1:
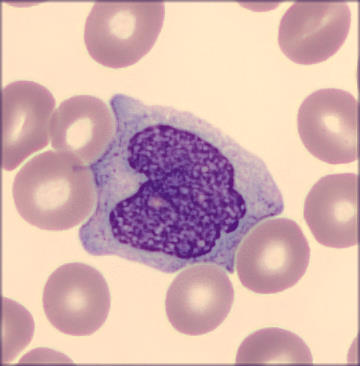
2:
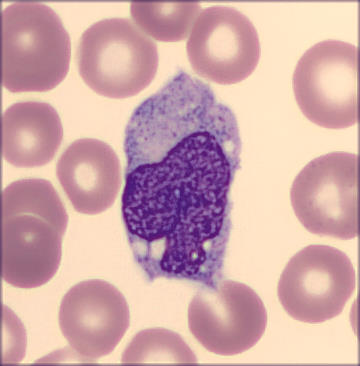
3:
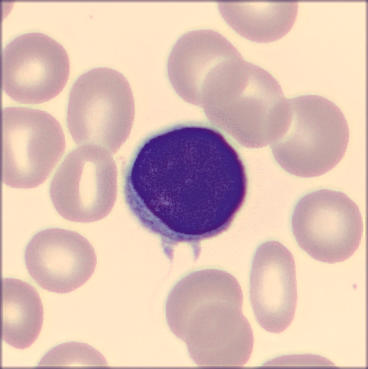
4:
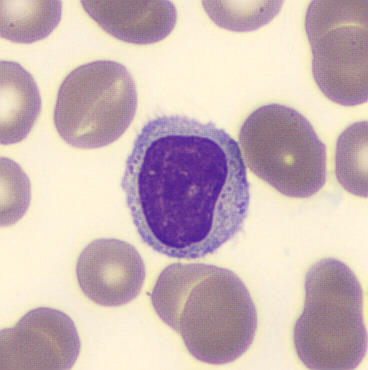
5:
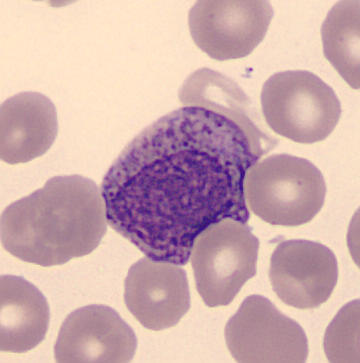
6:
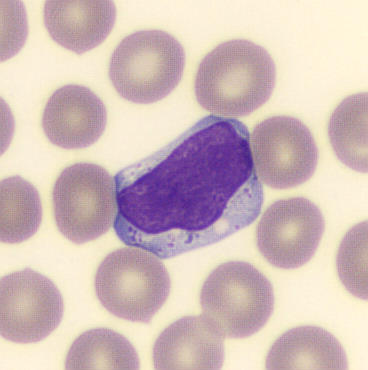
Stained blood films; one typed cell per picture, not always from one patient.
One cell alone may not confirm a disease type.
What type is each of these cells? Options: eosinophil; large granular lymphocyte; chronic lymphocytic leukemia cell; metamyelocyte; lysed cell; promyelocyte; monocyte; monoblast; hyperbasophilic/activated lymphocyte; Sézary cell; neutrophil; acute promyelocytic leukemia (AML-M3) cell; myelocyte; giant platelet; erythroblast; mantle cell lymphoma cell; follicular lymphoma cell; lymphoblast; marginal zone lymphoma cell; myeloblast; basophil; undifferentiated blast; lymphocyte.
1: monocyte
2: monocyte
3: Sézary cell
4: large granular lymphocyte
5: myelocyte
6: large granular lymphocyte